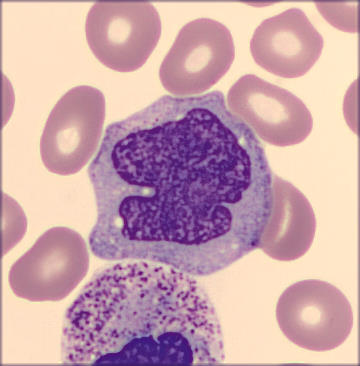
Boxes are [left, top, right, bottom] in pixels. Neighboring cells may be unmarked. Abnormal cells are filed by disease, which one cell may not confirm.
Stained blood film.
[59, 257, 224, 365]: neutrophil
[85, 89, 275, 278]: monocyte